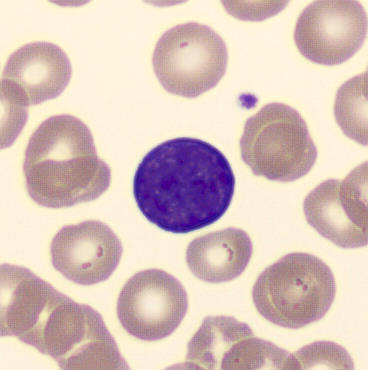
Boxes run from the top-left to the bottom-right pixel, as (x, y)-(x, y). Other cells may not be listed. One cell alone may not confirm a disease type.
Blood smear, cell morphology.
Lymphocyte: (129, 133)-(237, 236)